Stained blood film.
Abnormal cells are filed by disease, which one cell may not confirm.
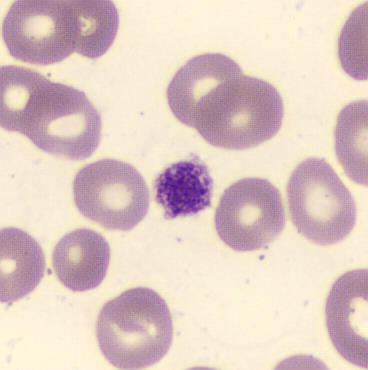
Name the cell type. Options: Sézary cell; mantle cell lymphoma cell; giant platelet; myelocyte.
Giant platelet.